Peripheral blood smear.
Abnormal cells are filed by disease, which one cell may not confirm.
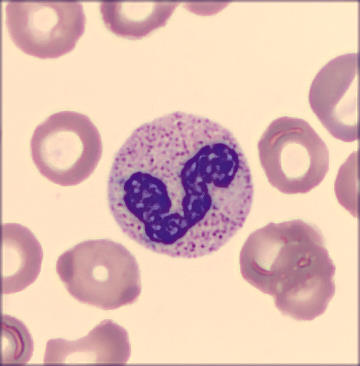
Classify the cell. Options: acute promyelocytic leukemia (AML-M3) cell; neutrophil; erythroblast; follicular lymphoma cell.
This is a neutrophil.